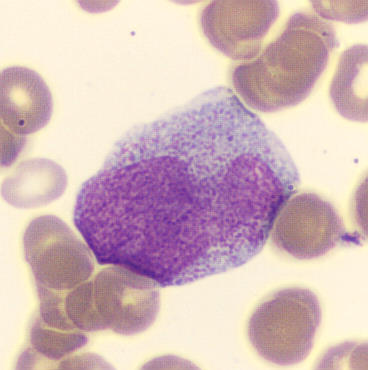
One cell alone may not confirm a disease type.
Blood smear, cell morphology.
Acute promyelocytic leukemia (AML-M3) cell.